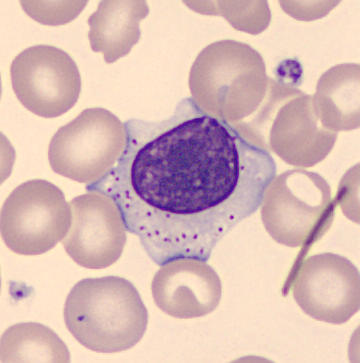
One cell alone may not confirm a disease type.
Peripheral blood smear.
This is a large granular lymphocyte.